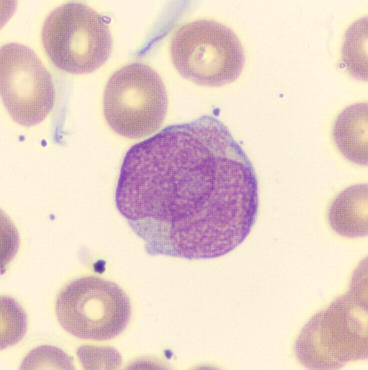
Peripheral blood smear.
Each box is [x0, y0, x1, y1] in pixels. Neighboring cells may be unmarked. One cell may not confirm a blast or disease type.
Acute promyelocytic leukemia (AML-M3) cell: [113, 114, 263, 263]